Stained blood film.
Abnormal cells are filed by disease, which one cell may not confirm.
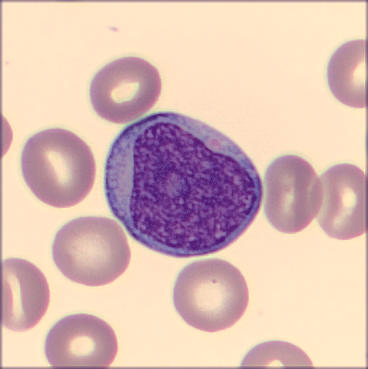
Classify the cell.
Myeloblast.